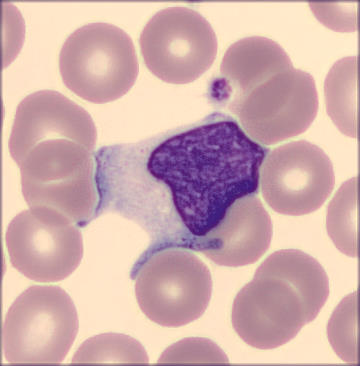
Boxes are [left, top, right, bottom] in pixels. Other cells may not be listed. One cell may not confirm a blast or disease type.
Stained blood film.
[99, 115, 265, 253]: hyperbasophilic/activated lymphocyte